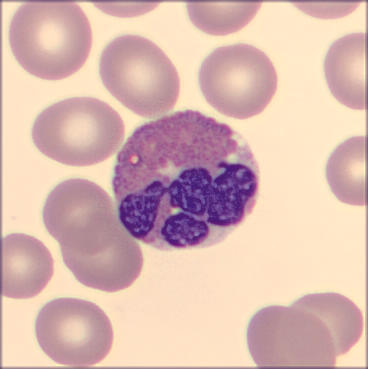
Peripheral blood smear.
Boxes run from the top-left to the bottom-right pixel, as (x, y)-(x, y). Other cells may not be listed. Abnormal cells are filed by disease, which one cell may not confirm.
Eosinophil: (110, 107)-(260, 251)